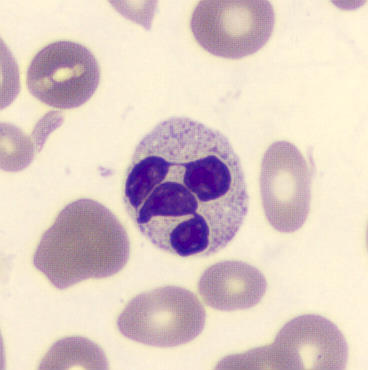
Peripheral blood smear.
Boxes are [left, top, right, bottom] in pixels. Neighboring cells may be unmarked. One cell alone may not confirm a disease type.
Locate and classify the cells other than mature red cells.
Neutrophil: [123, 115, 252, 261]